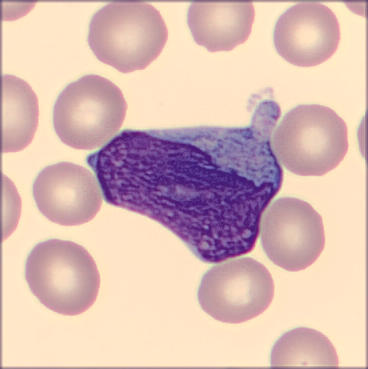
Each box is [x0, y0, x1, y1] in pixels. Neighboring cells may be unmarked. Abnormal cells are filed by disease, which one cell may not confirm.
Microscope photo of a blood film.
[83, 121, 282, 264]: lymphoblast